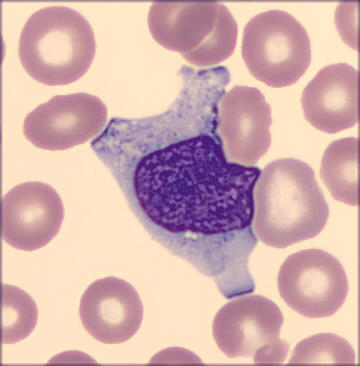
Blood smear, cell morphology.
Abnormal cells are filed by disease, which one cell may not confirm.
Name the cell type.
Hyperbasophilic/activated lymphocyte.